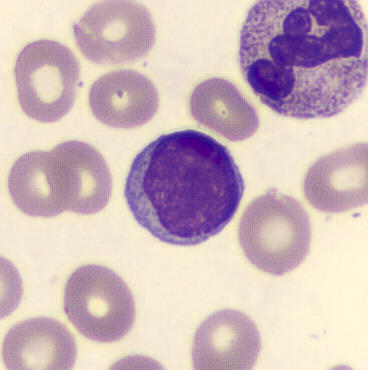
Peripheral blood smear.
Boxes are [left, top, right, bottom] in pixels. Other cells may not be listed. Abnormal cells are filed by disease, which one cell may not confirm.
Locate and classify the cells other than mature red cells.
Lymphocyte: [123, 127, 247, 249]
Neutrophil: [236, 0, 368, 124]